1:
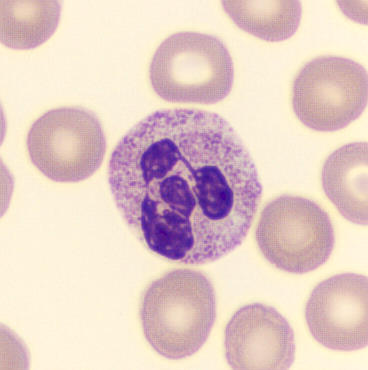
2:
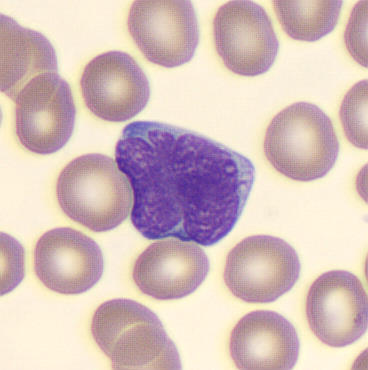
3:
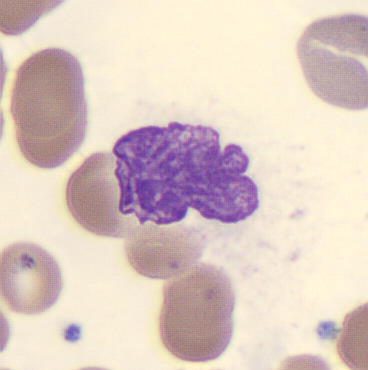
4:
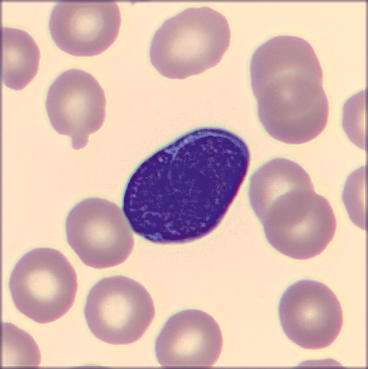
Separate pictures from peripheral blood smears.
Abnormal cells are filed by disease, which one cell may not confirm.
1: neutrophil
2: lymphoblast
3: lysed cell
4: lymphoblast